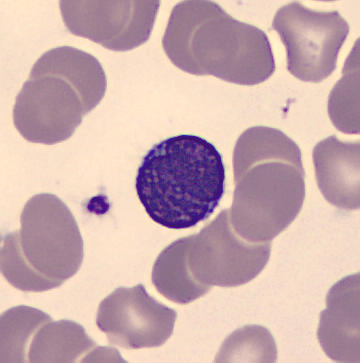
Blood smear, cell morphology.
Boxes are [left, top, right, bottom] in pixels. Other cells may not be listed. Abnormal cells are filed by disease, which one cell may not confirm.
Sézary cell: [132, 131, 226, 230]